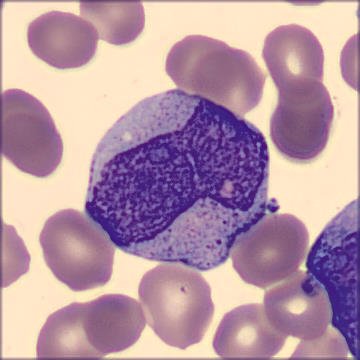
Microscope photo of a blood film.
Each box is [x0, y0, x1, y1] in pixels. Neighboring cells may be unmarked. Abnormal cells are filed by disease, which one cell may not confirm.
[85, 86, 268, 272]: acute promyelocytic leukemia (AML-M3) cell